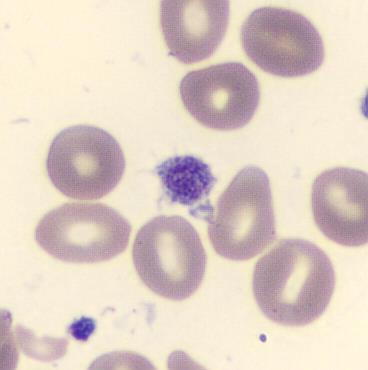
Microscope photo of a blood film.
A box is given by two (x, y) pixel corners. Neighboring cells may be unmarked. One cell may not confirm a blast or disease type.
Giant platelet: (148, 133)-(230, 210)